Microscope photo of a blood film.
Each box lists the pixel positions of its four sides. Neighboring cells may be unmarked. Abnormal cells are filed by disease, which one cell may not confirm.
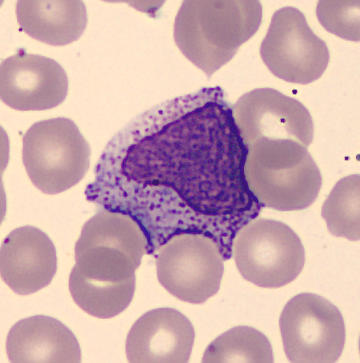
left=86, top=86, right=262, bottom=259: metamyelocyte
left=99, top=0, right=174, bottom=16: metamyelocyte